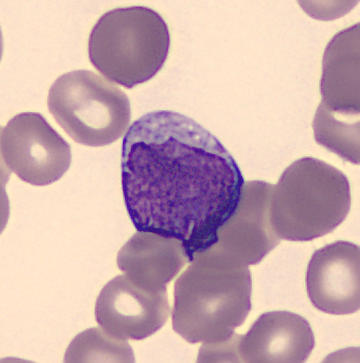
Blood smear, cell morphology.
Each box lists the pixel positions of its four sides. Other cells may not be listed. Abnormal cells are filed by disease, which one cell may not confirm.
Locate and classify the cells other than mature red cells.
Lymphoblast: left=119, top=108, right=244, bottom=253